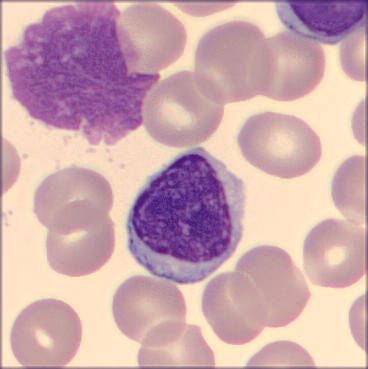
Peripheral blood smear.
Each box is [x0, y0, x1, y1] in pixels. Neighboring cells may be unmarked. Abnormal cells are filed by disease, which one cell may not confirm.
Lysed cell: [11, 0, 149, 144]
Chronic lymphocytic leukemia cell: [124, 145, 245, 285]